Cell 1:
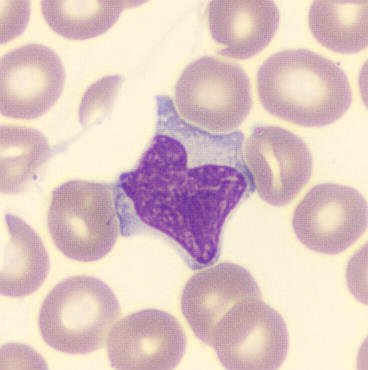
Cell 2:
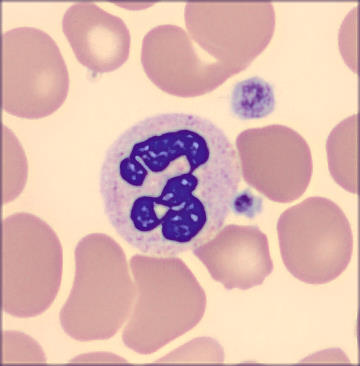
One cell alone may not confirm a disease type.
Stained blood films; one typed cell per picture, not always from one patient.
Cell 1: hyperbasophilic/activated lymphocyte
Cell 2: neutrophil